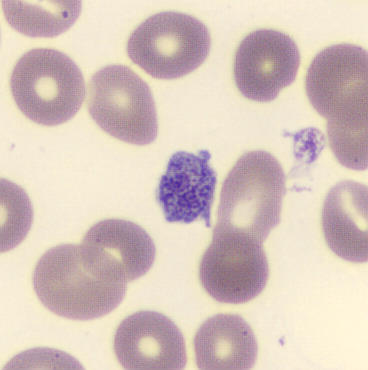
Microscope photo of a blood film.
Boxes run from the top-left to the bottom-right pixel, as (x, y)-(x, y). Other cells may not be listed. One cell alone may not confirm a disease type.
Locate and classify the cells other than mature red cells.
Giant platelet: (153, 149)-(220, 225)